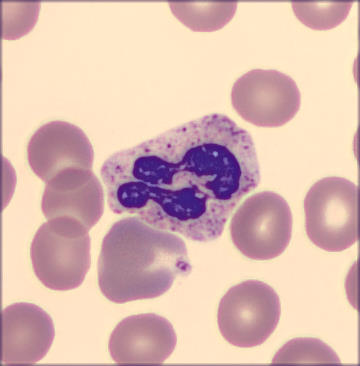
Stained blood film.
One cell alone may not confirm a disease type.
Classified as a neutrophil.